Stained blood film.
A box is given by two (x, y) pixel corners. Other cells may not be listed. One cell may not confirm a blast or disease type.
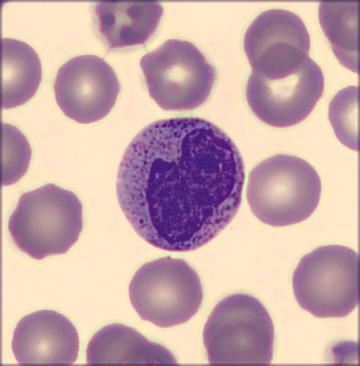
Metamyelocyte: (113, 116)-(246, 254)